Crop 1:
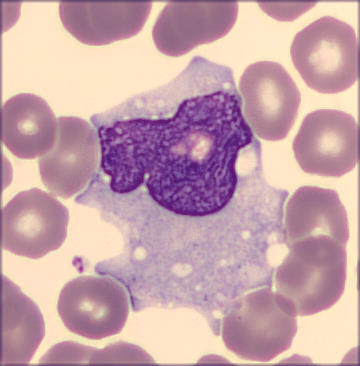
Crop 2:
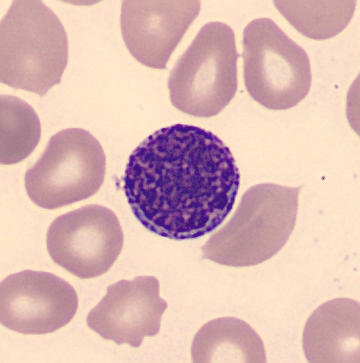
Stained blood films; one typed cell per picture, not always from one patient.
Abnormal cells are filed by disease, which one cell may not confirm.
Crop 1: monocyte
Crop 2: myelocyte